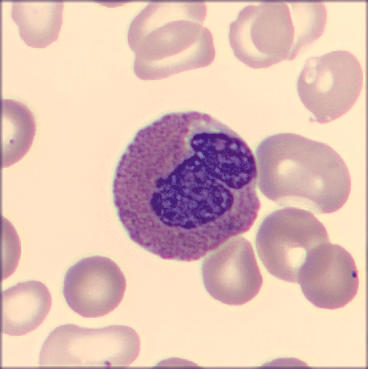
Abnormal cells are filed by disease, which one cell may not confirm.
Stained blood film.
Cell type: eosinophil.